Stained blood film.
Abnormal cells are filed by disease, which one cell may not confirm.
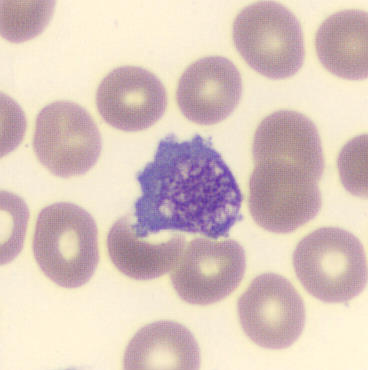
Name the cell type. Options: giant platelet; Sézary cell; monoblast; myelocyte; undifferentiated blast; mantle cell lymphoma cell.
Giant platelet.